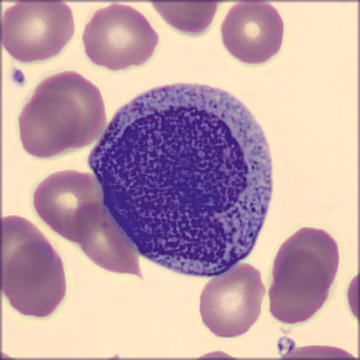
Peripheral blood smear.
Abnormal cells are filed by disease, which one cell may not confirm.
Acute promyelocytic leukemia (AML-M3) cell.